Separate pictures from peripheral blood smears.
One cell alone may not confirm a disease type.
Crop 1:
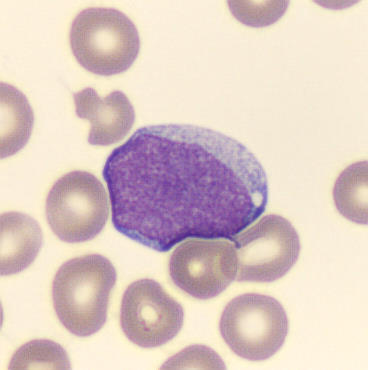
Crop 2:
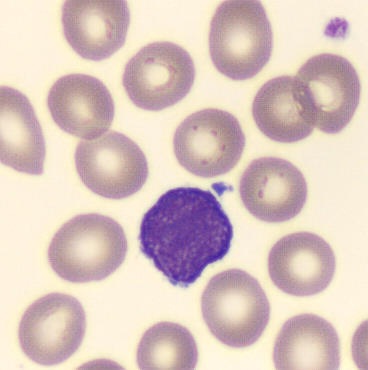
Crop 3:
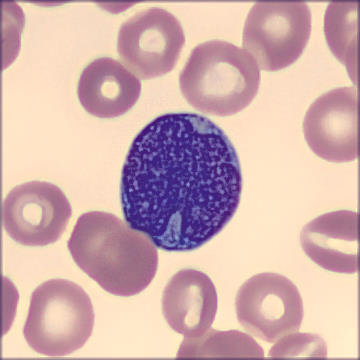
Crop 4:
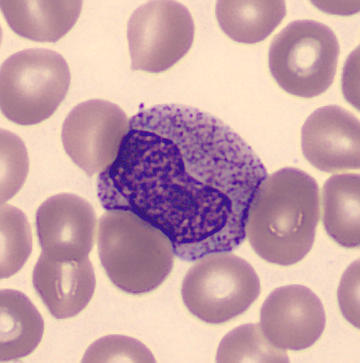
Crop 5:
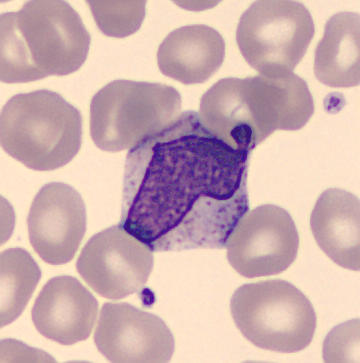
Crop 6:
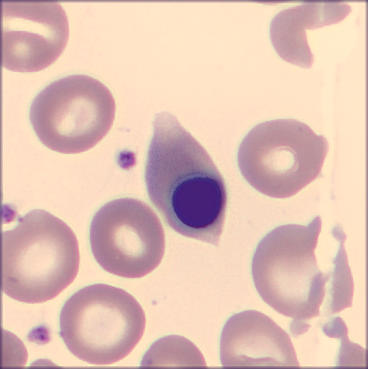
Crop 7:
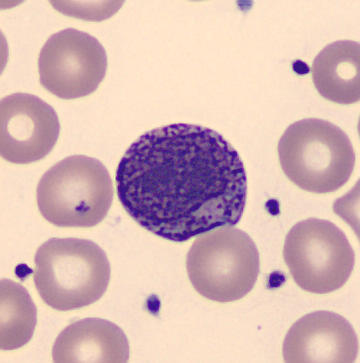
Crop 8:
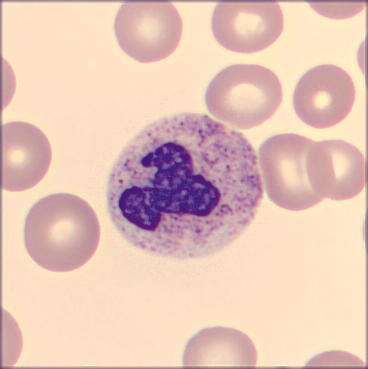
Crop 1: undifferentiated blast
Crop 2: lymphoblast
Crop 3: myeloblast
Crop 4: metamyelocyte
Crop 5: metamyelocyte
Crop 6: erythroblast
Crop 7: promyelocyte
Crop 8: neutrophil